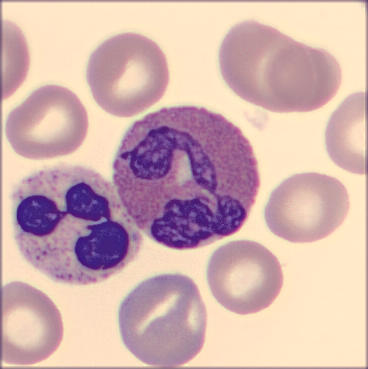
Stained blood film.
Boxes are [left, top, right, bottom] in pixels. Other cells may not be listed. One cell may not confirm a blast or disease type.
Neutrophil: [8, 162, 135, 287]
Eosinophil: [111, 102, 260, 252]